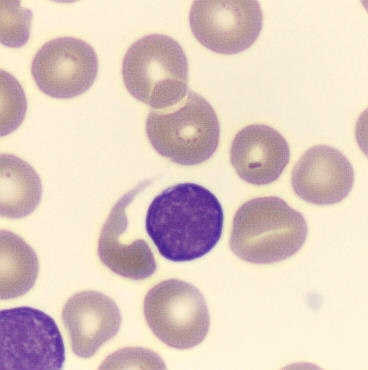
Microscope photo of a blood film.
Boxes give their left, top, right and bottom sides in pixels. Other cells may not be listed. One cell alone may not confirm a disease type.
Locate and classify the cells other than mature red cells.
Follicular lymphoma cell: left=145, top=178, right=225, bottom=261